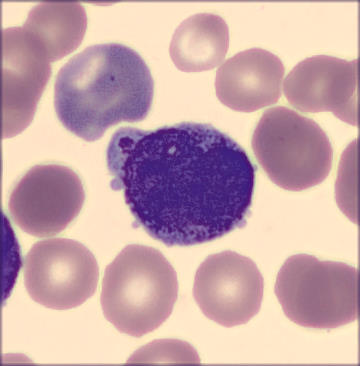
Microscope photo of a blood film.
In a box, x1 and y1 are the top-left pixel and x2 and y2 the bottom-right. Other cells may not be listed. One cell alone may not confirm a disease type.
x1=107 y1=119 x2=256 y2=247: acute promyelocytic leukemia (AML-M3) cell